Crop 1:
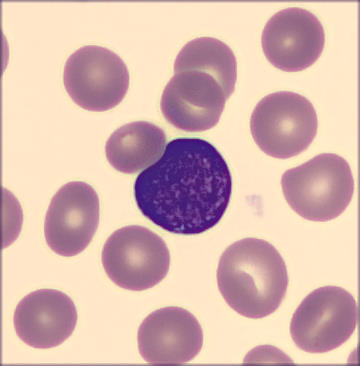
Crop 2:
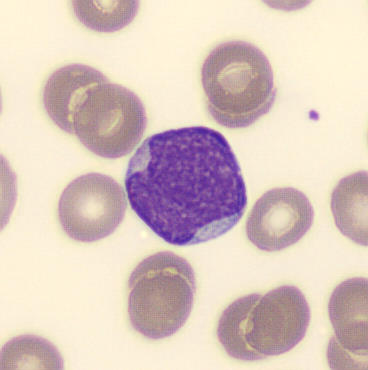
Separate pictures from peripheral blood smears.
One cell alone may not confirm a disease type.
Crop 1: follicular lymphoma cell
Crop 2: myeloblast